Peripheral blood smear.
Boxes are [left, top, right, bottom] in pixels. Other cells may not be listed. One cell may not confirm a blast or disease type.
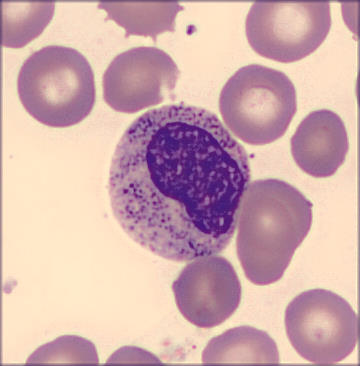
[105, 102, 250, 262]: metamyelocyte